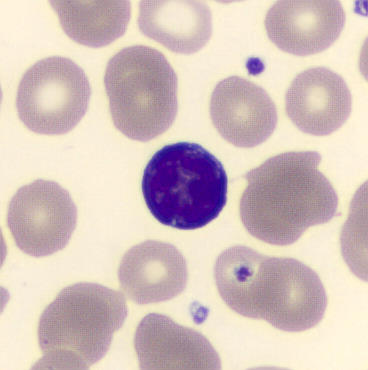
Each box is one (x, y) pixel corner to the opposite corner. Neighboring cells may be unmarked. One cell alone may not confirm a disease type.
Stained blood film.
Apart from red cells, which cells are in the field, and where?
Chronic lymphocytic leukemia cell: (138, 138) to (230, 231)